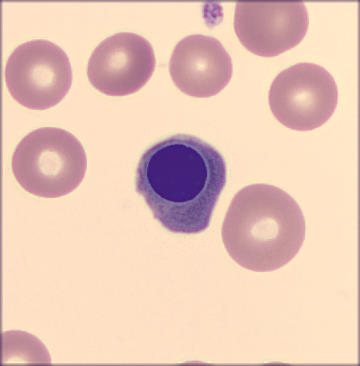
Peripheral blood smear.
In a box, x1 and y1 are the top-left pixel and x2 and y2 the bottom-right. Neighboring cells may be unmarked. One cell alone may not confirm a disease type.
Erythroblast: x1=135 y1=132 x2=227 y2=234